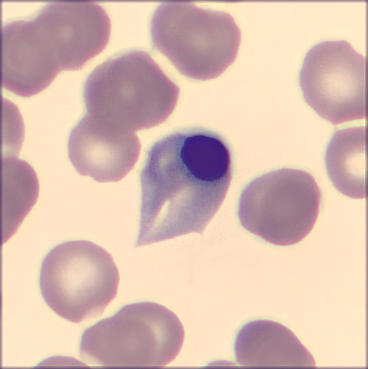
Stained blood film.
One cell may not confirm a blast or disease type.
This is an erythroblast.